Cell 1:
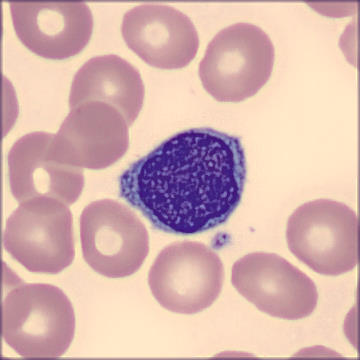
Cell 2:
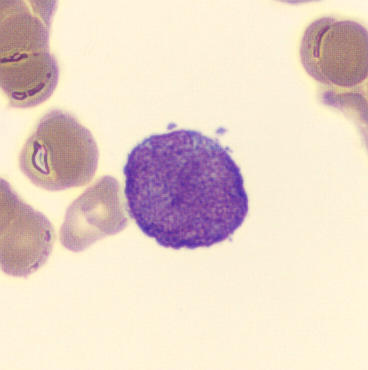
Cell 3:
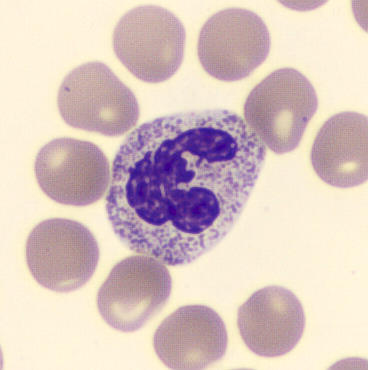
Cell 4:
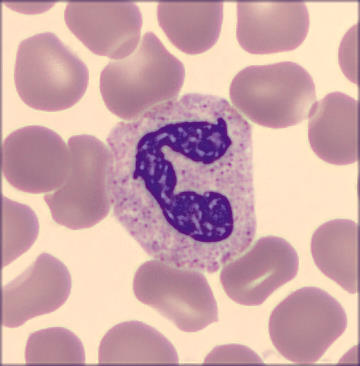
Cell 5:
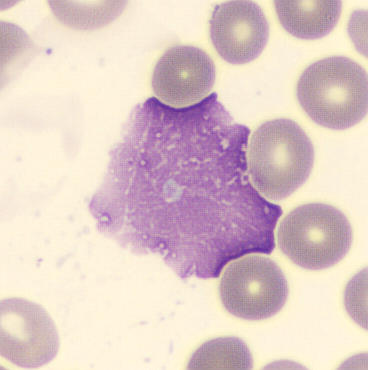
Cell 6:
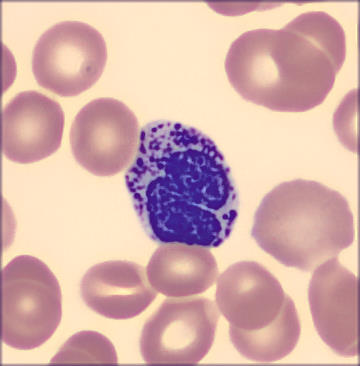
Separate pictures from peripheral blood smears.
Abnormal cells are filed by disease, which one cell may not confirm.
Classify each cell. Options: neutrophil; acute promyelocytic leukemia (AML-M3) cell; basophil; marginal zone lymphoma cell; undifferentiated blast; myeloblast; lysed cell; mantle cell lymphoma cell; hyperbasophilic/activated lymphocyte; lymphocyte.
Cell 1: mantle cell lymphoma cell
Cell 2: acute promyelocytic leukemia (AML-M3) cell
Cell 3: neutrophil
Cell 4: neutrophil
Cell 5: lysed cell
Cell 6: basophil